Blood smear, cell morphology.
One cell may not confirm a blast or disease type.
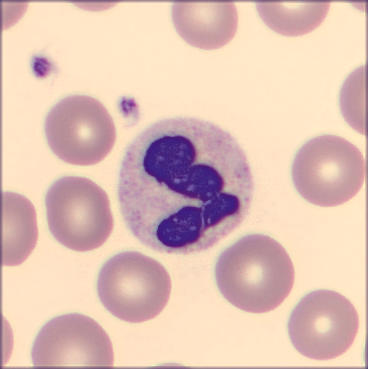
Cell type: neutrophil.